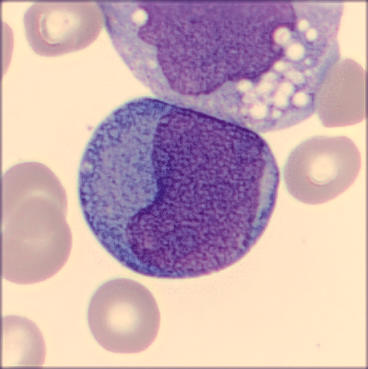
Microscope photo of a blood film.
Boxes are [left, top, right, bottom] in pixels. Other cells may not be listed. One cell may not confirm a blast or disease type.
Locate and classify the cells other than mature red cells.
Monoblast: [77, 94, 275, 281]
Lysed cell: [94, 1, 368, 93]